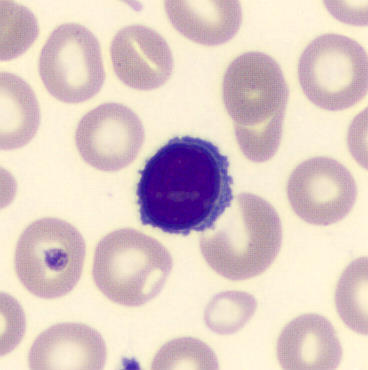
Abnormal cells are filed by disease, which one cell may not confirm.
Stained blood film.
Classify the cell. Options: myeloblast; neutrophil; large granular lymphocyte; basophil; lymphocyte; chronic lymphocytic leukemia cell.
The cell is a lymphocyte.